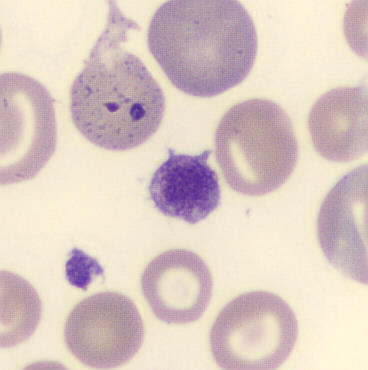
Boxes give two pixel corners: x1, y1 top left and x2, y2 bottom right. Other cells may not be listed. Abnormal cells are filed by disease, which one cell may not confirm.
Stained blood film.
x1=146 y1=153 x2=221 y2=223: giant platelet